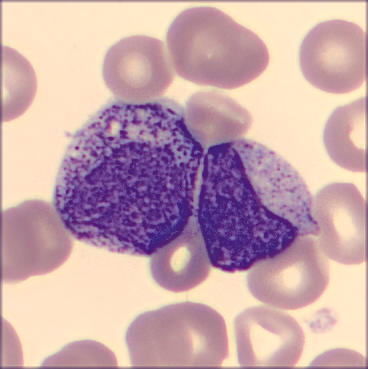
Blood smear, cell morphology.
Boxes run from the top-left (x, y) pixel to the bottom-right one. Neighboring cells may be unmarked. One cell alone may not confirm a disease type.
Promyelocyte: (49, 96) to (204, 257)
Myelocyte: (193, 135) to (315, 273)